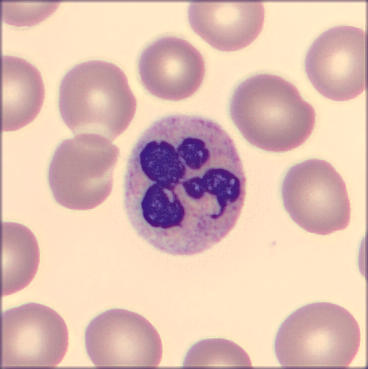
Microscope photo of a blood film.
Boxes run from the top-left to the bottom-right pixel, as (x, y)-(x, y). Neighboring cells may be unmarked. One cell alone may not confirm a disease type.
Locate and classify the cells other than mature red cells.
Neutrophil: (122, 114)-(247, 258)